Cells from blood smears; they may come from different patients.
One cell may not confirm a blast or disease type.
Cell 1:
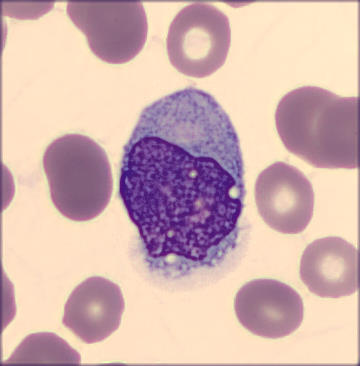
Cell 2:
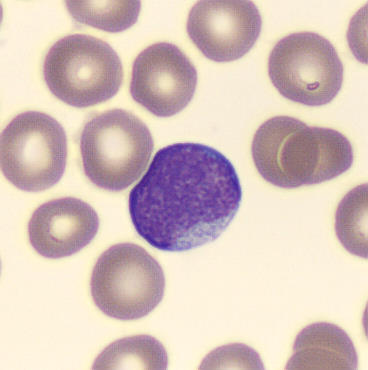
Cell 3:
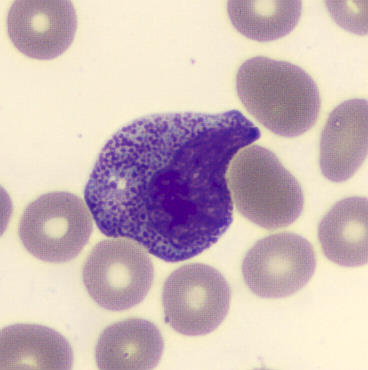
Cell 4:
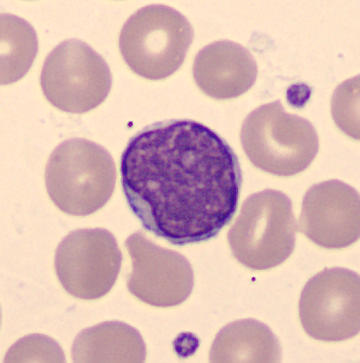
Cell 1: monocyte
Cell 2: undifferentiated blast
Cell 3: promyelocyte
Cell 4: mantle cell lymphoma cell